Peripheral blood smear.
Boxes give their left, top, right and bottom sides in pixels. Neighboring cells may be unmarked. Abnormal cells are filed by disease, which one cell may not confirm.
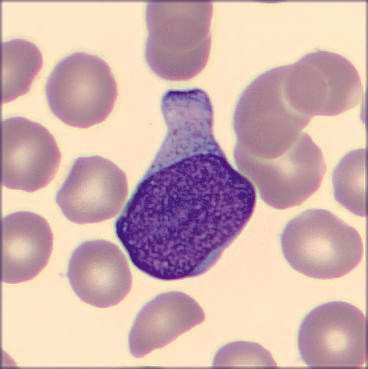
left=114, top=78, right=256, bottom=235: myeloblast